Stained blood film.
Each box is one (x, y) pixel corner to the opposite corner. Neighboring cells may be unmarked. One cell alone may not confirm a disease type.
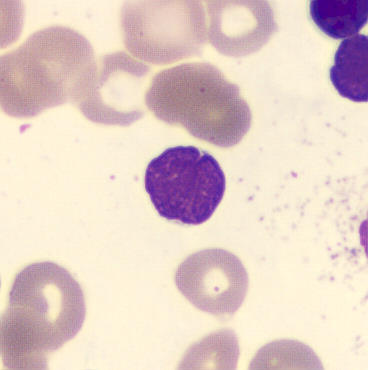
Follicular lymphoma cell: (139, 142) to (229, 228)